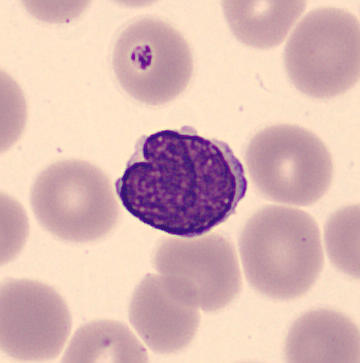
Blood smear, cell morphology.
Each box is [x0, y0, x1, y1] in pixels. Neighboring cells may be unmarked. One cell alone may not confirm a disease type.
Sézary cell: [117, 124, 243, 238]